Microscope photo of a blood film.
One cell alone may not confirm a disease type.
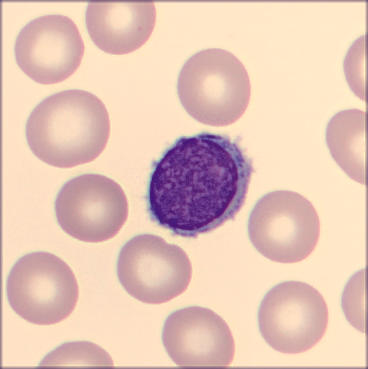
Cell type: marginal zone lymphoma cell.